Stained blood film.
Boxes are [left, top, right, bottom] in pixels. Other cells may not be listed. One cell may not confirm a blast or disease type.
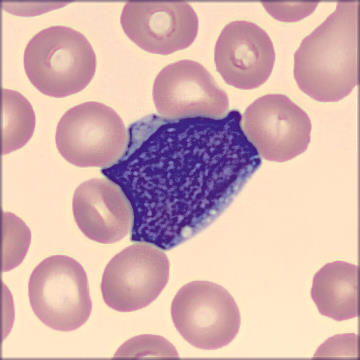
Lymphoblast: [101, 104, 263, 251]